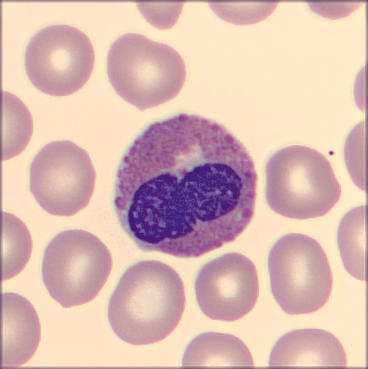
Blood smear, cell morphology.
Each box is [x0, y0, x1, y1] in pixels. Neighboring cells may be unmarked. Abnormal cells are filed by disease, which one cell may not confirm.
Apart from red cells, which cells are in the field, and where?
Eosinophil: [111, 112, 259, 261]